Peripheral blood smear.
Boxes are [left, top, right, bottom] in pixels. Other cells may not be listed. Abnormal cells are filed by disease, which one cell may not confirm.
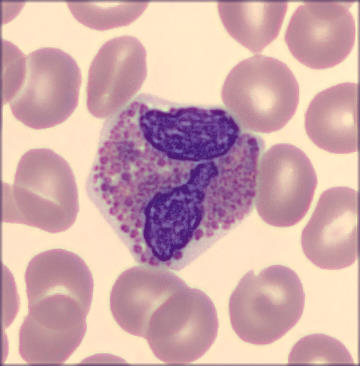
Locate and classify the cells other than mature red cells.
Eosinophil: [86, 90, 261, 272]